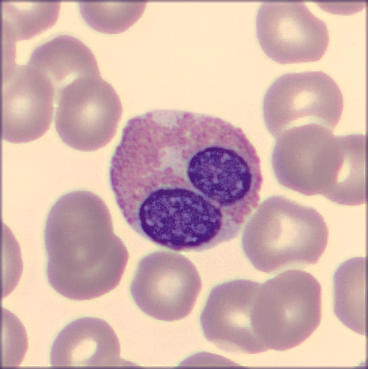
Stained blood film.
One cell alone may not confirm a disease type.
The cell is an eosinophil.